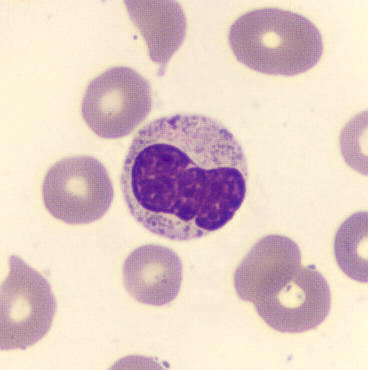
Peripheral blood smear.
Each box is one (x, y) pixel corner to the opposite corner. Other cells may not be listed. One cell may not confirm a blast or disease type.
Neutrophil: (120, 109) to (250, 243)